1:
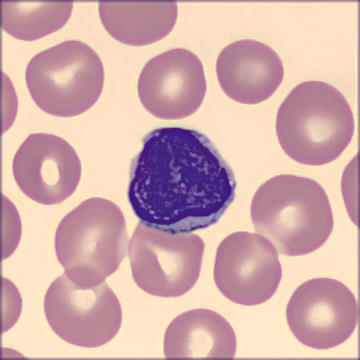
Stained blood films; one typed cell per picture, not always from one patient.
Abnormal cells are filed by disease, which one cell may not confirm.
Chronic lymphocytic leukemia cell.
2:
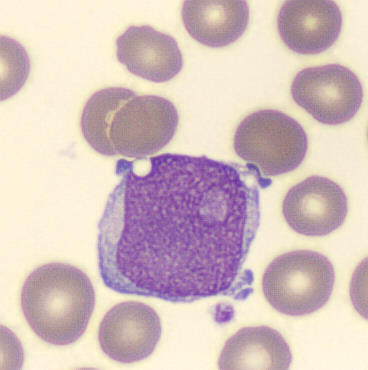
Undifferentiated blast.
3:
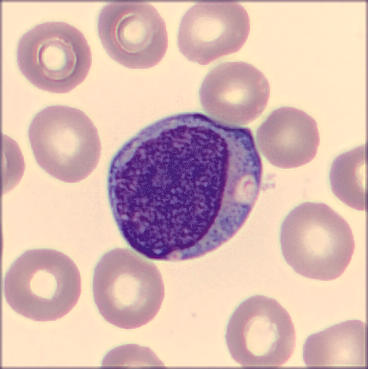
Myeloblast.